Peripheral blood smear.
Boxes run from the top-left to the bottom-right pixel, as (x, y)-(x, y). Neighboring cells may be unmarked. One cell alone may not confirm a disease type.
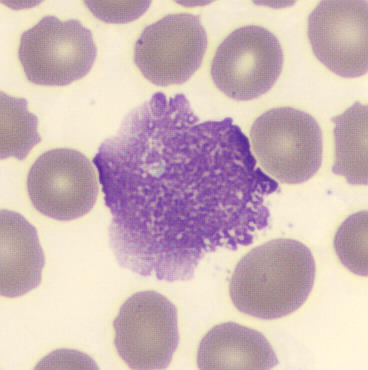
(91, 90)-(273, 286): lysed cell